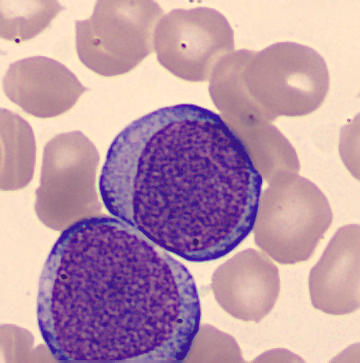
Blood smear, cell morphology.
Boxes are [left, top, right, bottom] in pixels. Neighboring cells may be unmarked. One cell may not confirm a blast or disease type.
[36, 214, 200, 363]: monoblast
[96, 102, 260, 264]: monoblast